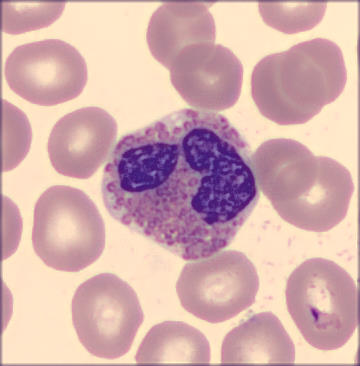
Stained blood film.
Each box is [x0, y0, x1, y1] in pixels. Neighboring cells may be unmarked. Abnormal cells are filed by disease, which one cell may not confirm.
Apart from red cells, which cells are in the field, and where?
Eosinophil: [99, 107, 257, 262]